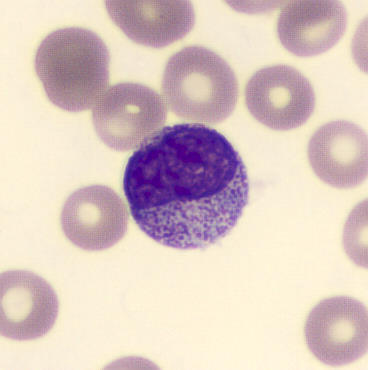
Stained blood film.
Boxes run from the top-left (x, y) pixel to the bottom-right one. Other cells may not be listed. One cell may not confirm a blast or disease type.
Myelocyte: (121, 121) to (253, 253)